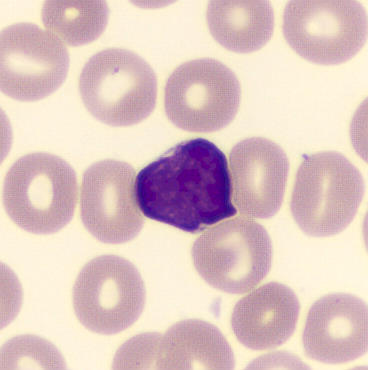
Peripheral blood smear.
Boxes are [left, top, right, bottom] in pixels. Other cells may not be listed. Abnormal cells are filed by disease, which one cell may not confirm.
[130, 136, 235, 234]: follicular lymphoma cell